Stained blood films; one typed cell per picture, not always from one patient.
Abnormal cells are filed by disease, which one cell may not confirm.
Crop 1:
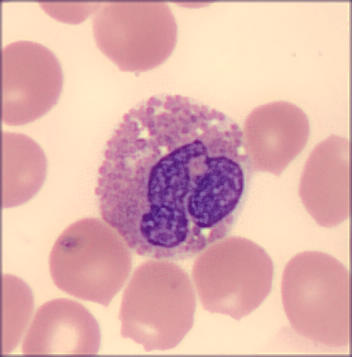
Eosinophil.
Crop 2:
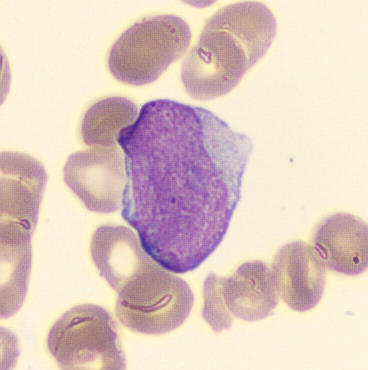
Acute promyelocytic leukemia (AML-M3) cell.
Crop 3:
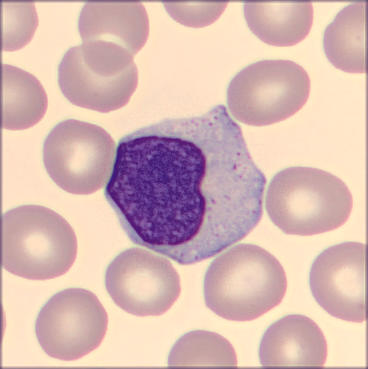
Large granular lymphocyte.